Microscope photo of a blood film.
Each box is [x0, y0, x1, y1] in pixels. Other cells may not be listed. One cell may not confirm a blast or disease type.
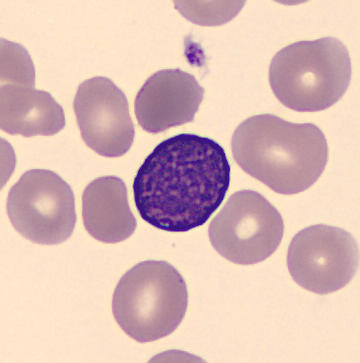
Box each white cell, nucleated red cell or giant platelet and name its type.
Lymphocyte: [131, 132, 231, 233]